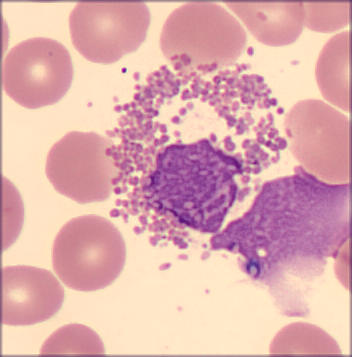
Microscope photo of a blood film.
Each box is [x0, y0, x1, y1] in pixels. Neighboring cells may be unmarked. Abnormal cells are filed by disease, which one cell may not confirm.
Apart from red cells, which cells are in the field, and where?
Eosinophil: [109, 54, 281, 251]
Eosinophil: [216, 171, 349, 313]